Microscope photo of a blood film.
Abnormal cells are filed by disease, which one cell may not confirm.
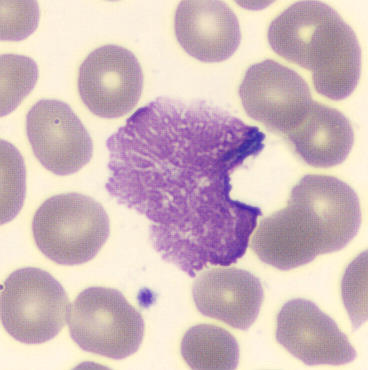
Lysed cell.